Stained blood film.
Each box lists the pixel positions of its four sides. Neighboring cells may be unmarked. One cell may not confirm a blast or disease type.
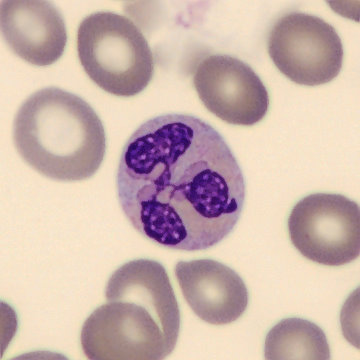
left=113, top=112, right=248, bottom=254: neutrophil